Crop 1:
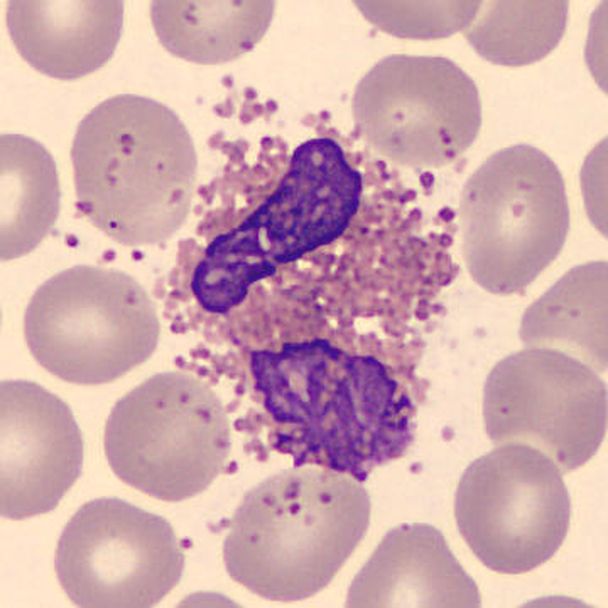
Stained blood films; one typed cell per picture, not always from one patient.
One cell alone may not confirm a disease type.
Eosinophil.
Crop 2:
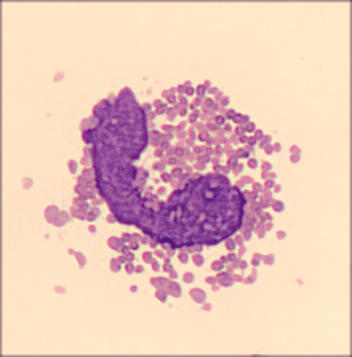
Eosinophil.